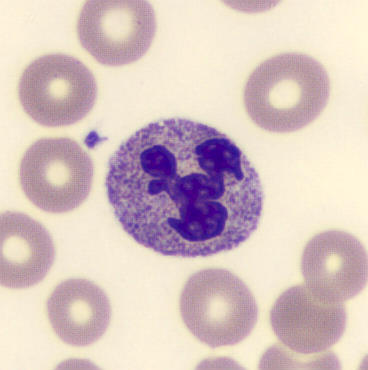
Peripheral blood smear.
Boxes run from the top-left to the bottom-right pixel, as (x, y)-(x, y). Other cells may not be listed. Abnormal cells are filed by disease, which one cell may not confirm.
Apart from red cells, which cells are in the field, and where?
Neutrophil: (102, 114)-(266, 261)